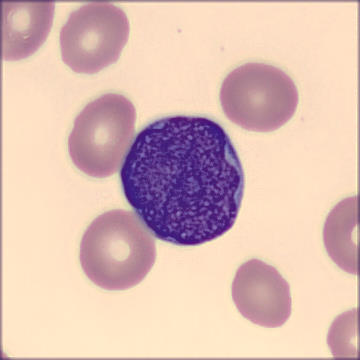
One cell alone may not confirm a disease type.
Stained blood film.
This is an undifferentiated blast.